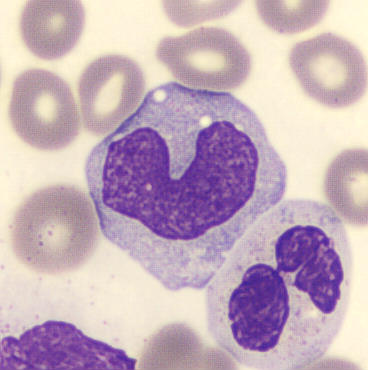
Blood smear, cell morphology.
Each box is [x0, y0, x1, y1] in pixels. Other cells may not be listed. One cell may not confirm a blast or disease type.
Monocyte: [86, 80, 286, 294]